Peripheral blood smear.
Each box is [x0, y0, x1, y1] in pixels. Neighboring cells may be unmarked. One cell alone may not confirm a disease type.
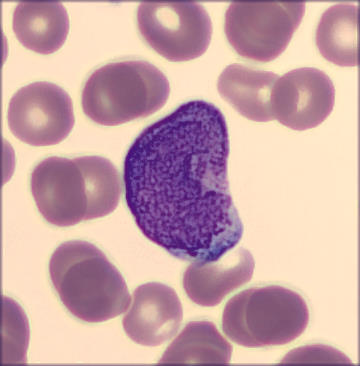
Myeloblast: [121, 99, 242, 264]